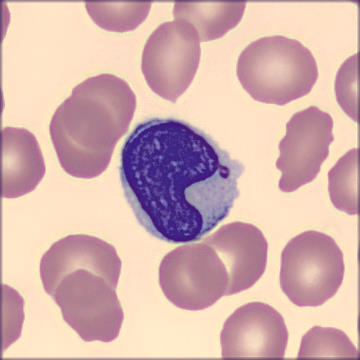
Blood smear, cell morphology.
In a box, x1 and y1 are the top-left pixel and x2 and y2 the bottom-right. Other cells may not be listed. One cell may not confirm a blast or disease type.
Chronic lymphocytic leukemia cell: x1=118 y1=114 x2=242 y2=243